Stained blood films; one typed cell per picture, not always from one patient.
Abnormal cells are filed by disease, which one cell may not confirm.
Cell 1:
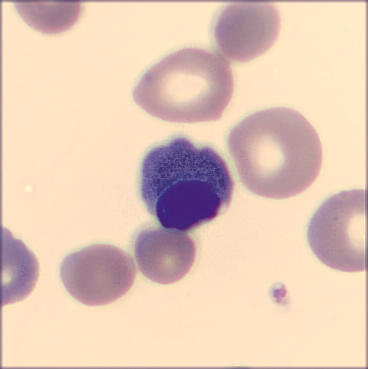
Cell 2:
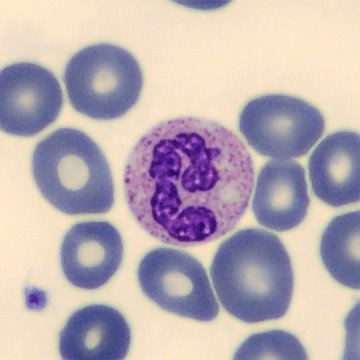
Cell 1: erythroblast
Cell 2: neutrophil